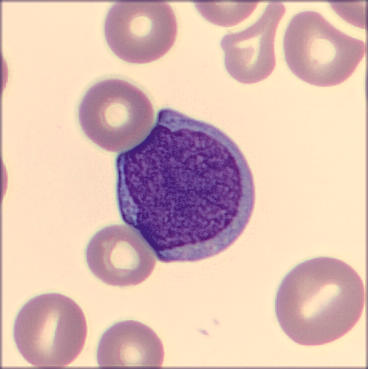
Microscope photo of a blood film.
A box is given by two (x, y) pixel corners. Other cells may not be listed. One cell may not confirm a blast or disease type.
Myeloblast: (112, 108)-(256, 263)